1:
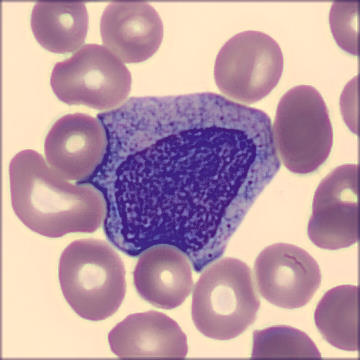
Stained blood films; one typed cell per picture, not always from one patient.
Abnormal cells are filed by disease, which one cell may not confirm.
Acute promyelocytic leukemia (AML-M3) cell.
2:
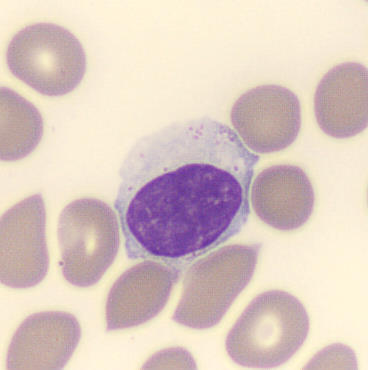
Large granular lymphocyte.